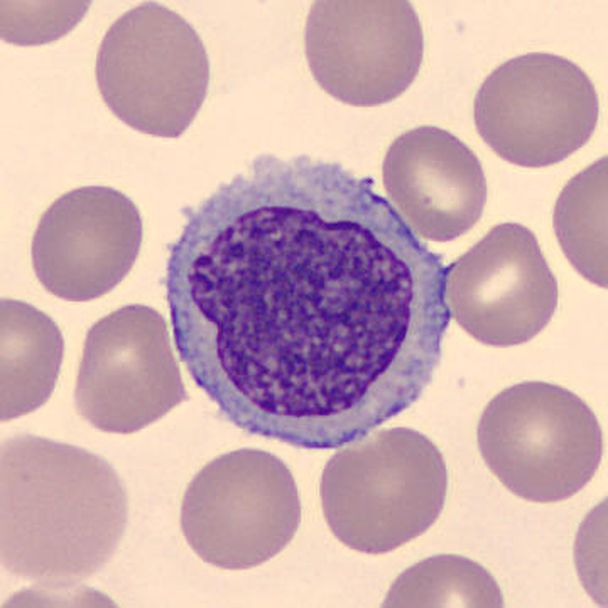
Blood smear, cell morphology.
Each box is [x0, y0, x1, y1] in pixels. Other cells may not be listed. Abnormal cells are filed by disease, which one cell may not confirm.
Marginal zone lymphoma cell: [161, 152, 454, 456]